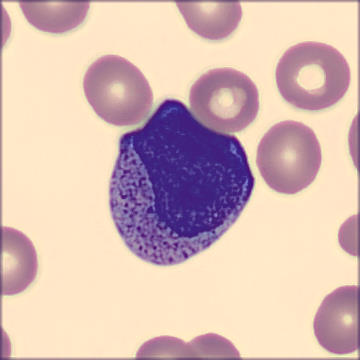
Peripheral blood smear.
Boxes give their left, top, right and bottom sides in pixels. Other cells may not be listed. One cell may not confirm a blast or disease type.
left=106, top=99, right=255, bottom=268: acute promyelocytic leukemia (AML-M3) cell